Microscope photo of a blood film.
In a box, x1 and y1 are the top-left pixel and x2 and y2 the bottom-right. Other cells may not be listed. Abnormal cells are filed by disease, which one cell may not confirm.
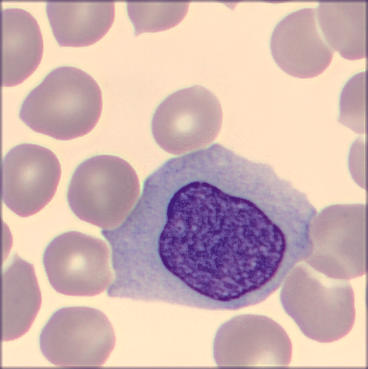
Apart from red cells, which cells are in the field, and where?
Monocyte: x1=104 y1=143 x2=315 y2=314